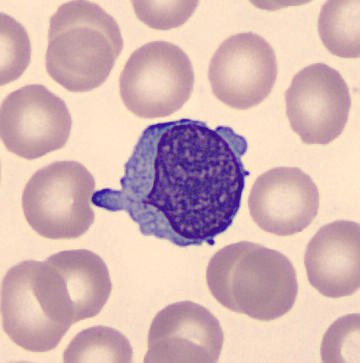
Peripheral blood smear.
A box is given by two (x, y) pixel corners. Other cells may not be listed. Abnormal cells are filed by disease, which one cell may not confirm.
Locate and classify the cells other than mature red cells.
Hyperbasophilic/activated lymphocyte: (119, 115)-(250, 248)